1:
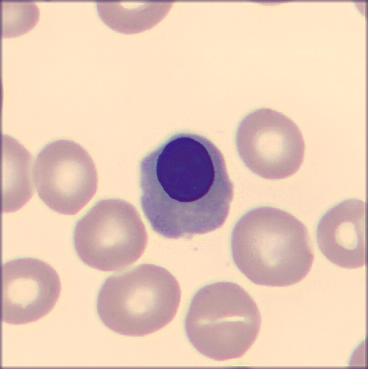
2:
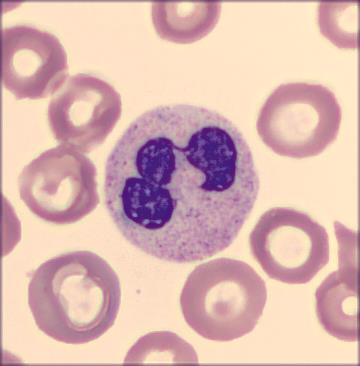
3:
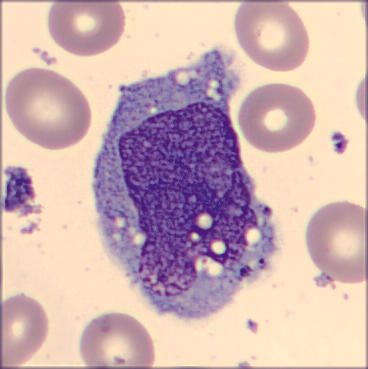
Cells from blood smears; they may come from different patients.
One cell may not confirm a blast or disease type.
1: erythroblast
2: neutrophil
3: monoblast